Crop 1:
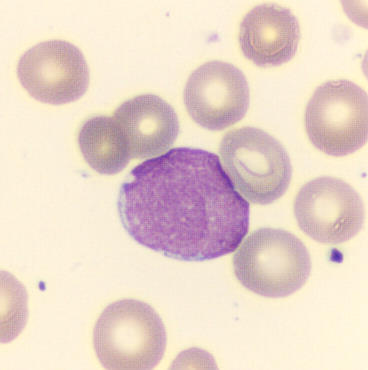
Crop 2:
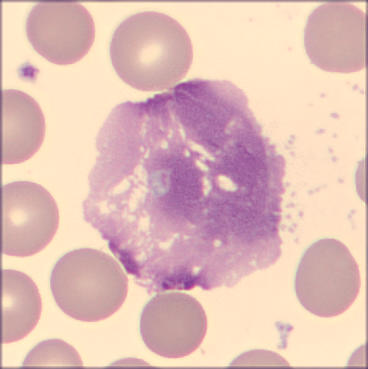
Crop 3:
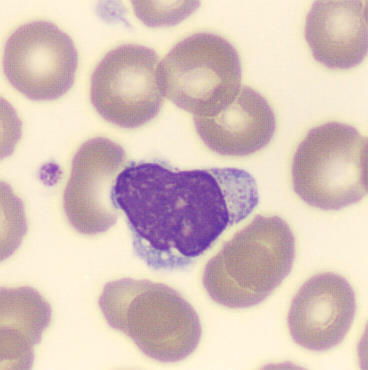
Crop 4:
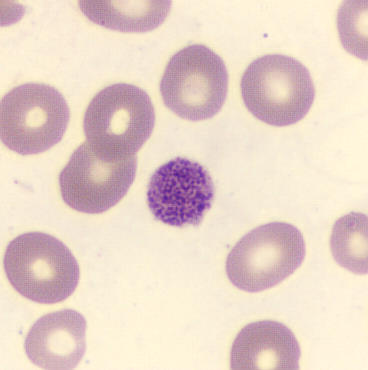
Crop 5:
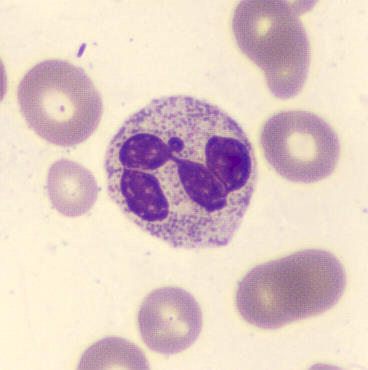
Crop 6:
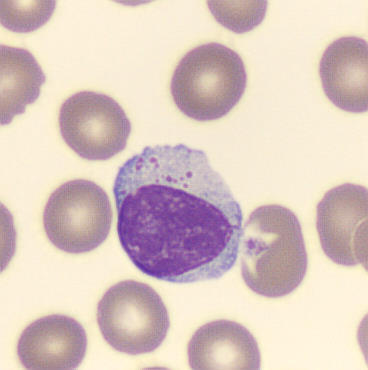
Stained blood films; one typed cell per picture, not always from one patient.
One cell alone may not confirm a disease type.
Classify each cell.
Crop 1: lymphoblast
Crop 2: lysed cell
Crop 3: large granular lymphocyte
Crop 4: giant platelet
Crop 5: neutrophil
Crop 6: large granular lymphocyte